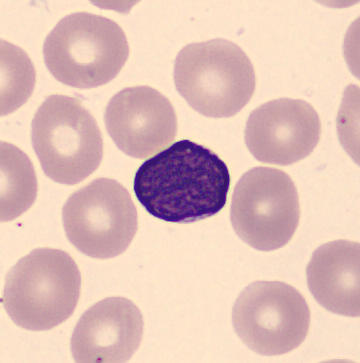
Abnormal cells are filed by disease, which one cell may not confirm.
Blood smear, cell morphology.
This is a follicular lymphoma cell.